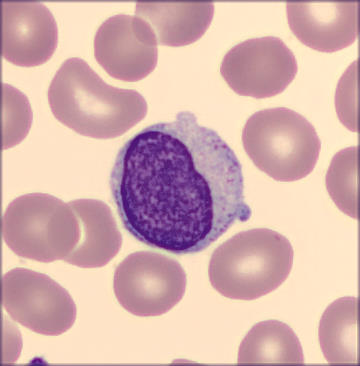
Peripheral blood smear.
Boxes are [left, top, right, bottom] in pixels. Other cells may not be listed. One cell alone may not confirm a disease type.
[110, 110, 244, 257]: large granular lymphocyte